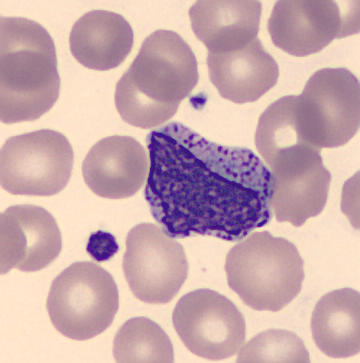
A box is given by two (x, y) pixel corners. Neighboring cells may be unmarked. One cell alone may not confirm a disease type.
Microscope photo of a blood film.
Myelocyte: (141, 120)-(273, 244)